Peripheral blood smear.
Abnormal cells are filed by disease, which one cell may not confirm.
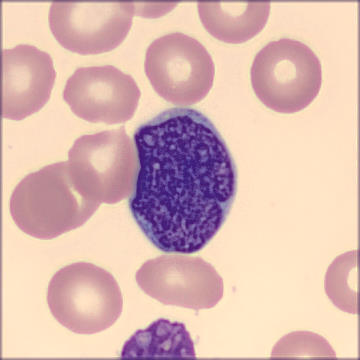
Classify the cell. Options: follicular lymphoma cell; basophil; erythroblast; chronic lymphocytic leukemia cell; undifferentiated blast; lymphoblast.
The cell is an undifferentiated blast.